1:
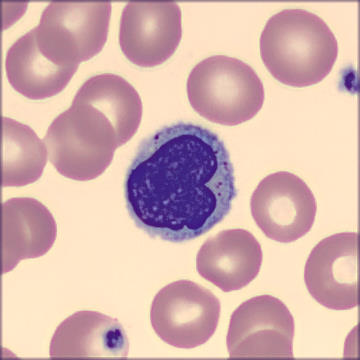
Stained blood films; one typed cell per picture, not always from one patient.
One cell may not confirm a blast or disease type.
Large granular lymphocyte.
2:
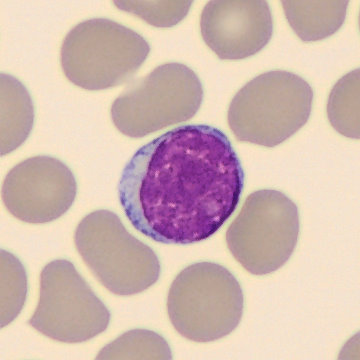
Chronic lymphocytic leukemia cell.
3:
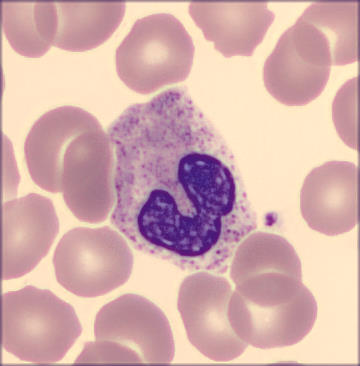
Neutrophil.
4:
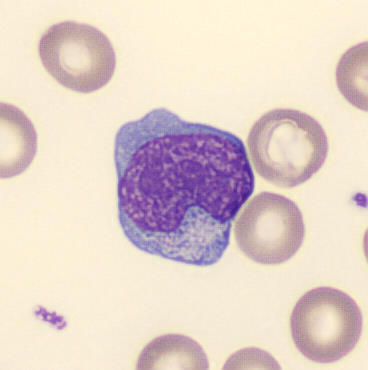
Hyperbasophilic/activated lymphocyte.